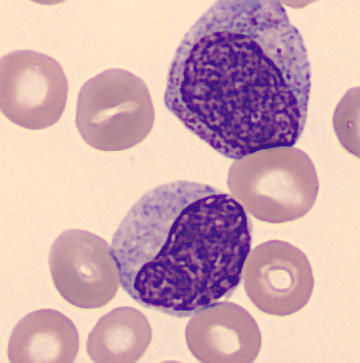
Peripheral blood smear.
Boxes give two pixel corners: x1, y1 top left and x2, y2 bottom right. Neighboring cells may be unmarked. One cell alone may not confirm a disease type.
Metamyelocyte: x1=109 y1=176 x2=252 y2=317
Myelocyte: x1=162 y1=0 x2=316 y2=139